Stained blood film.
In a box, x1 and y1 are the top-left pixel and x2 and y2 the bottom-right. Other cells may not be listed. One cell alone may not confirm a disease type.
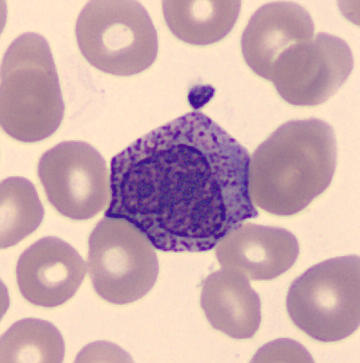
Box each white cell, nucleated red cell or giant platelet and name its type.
Metamyelocyte: x1=104 y1=112 x2=255 y2=255